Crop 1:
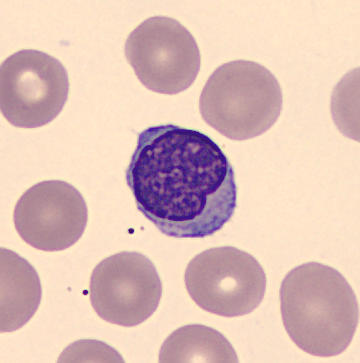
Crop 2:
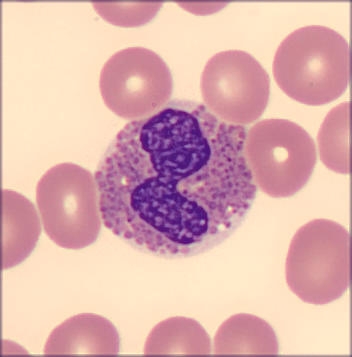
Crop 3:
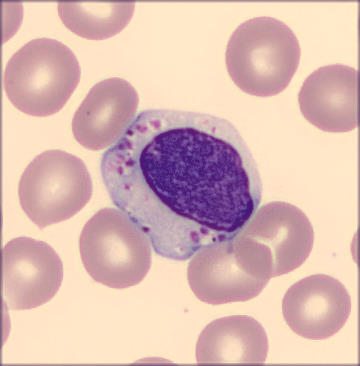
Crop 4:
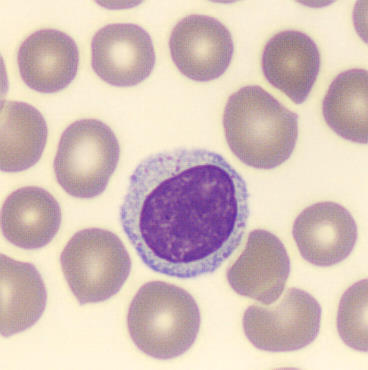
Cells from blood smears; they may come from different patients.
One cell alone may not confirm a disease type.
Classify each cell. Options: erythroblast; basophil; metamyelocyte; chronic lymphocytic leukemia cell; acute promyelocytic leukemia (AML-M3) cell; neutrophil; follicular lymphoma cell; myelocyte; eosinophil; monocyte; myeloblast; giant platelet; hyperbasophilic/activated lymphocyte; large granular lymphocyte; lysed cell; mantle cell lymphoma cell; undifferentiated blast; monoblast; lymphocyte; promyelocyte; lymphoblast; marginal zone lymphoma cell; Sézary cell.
Crop 1: chronic lymphocytic leukemia cell
Crop 2: eosinophil
Crop 3: large granular lymphocyte
Crop 4: large granular lymphocyte